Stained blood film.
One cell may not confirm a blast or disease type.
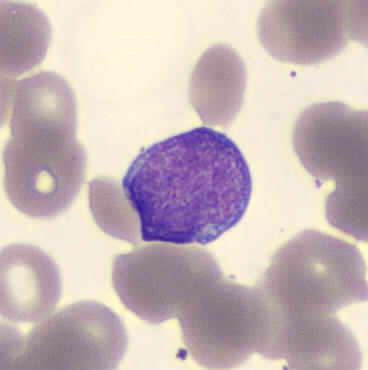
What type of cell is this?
Undifferentiated blast.